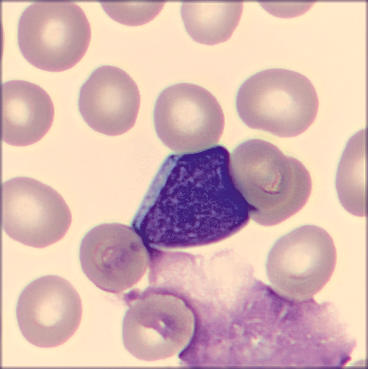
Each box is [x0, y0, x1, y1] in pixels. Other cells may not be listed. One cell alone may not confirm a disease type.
Stained blood film.
[117, 256, 345, 369]: lysed cell
[132, 138, 249, 252]: chronic lymphocytic leukemia cell